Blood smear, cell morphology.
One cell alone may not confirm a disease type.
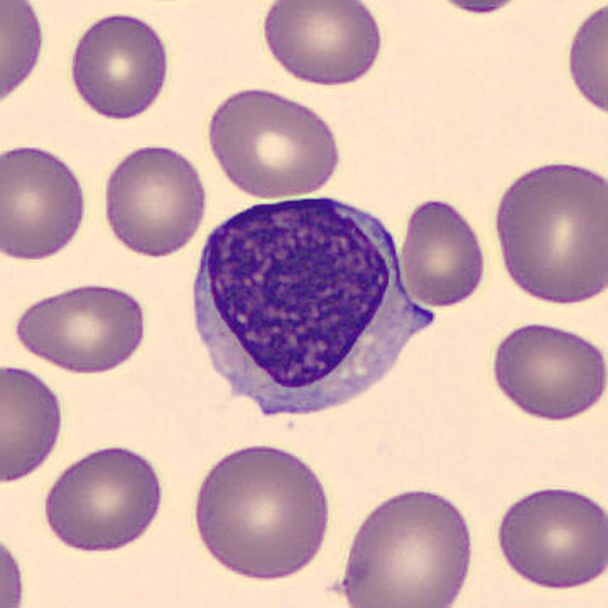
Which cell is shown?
Marginal zone lymphoma cell.